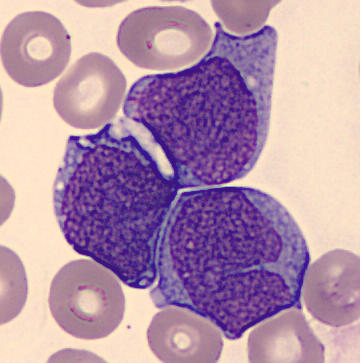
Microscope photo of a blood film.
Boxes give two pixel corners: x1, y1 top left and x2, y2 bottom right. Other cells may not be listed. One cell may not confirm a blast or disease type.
3 cells are marked: myeloblast (3).
Myeloblast: x1=51 y1=122 x2=198 y2=290
Myeloblast: x1=121 y1=24 x2=274 y2=185
Myeloblast: x1=151 y1=186 x2=309 y2=338